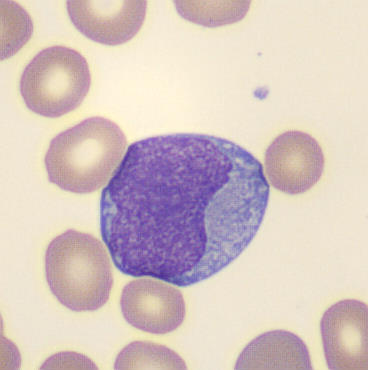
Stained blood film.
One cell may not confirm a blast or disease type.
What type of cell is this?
This is a myeloblast.